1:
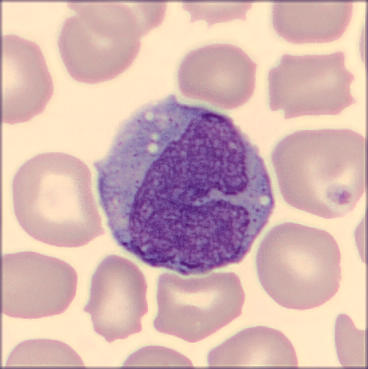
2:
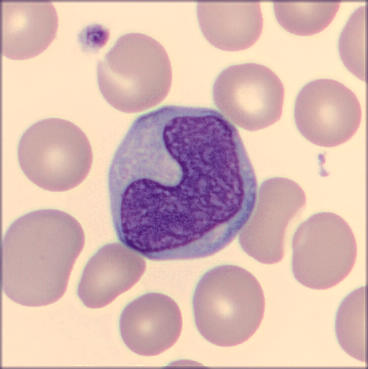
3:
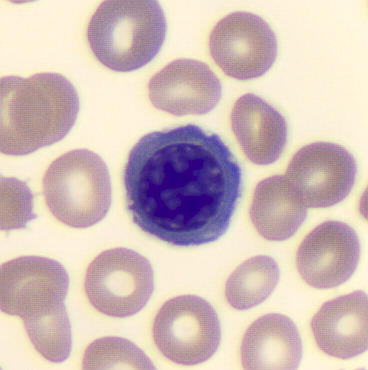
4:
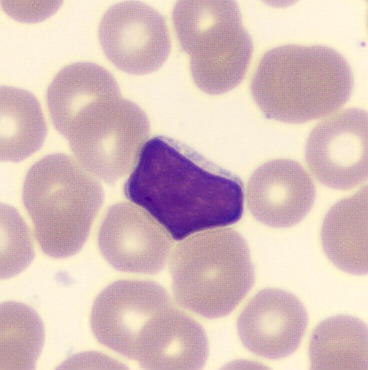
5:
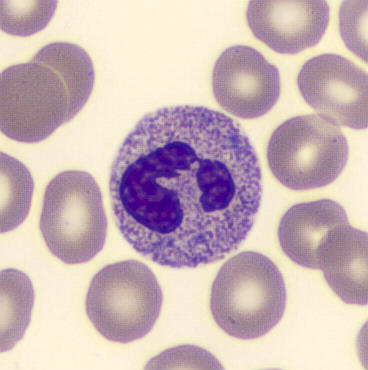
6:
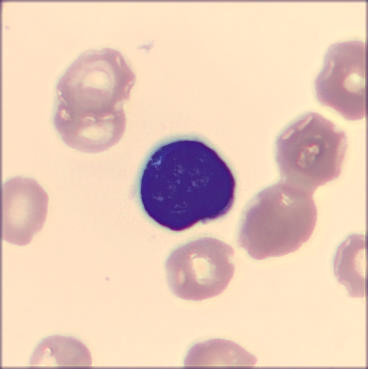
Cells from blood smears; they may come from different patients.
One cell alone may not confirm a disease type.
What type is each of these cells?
1: monocyte
2: hyperbasophilic/activated lymphocyte
3: erythroblast
4: follicular lymphoma cell
5: neutrophil
6: lymphoblast